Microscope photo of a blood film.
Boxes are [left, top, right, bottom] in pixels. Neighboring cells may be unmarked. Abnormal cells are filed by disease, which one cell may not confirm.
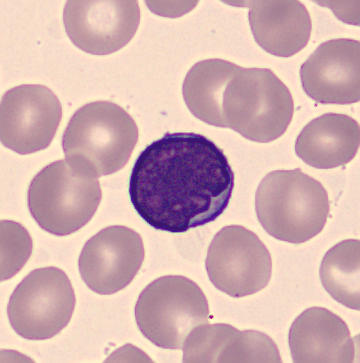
Sézary cell: [126, 131, 235, 234]